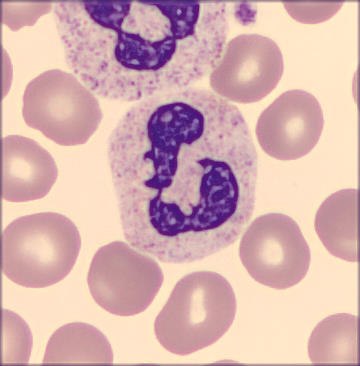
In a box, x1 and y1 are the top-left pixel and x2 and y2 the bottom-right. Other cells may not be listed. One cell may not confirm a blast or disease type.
Microscope photo of a blood film.
x1=107 y1=86 x2=259 y2=265: neutrophil